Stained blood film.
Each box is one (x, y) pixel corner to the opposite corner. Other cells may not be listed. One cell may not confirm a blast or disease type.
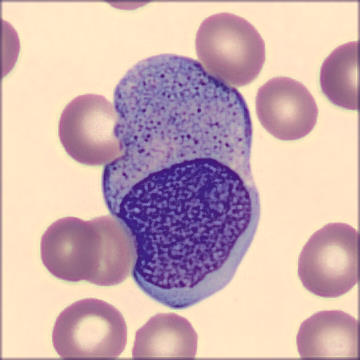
Acute promyelocytic leukemia (AML-M3) cell: (102, 46) to (264, 317)